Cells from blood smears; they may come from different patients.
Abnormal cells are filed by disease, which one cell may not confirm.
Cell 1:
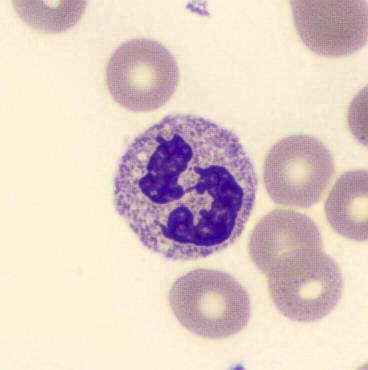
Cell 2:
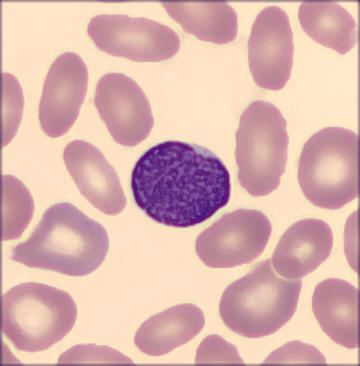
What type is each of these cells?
Cell 1: neutrophil
Cell 2: lymphoblast